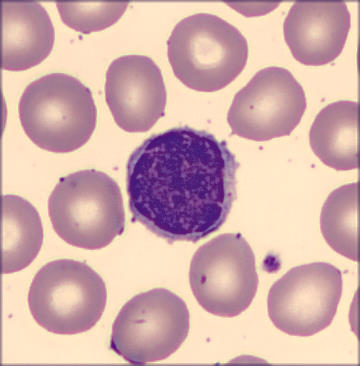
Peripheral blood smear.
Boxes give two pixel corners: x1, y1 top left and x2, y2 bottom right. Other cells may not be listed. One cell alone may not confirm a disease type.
x1=125 y1=124 x2=239 y2=245: large granular lymphocyte